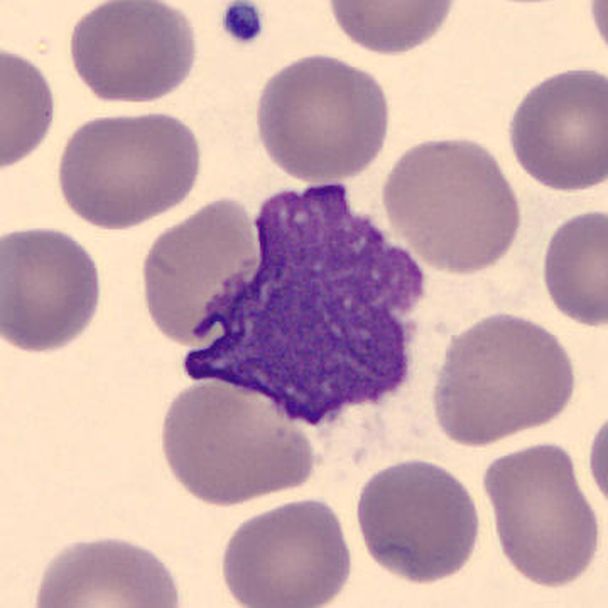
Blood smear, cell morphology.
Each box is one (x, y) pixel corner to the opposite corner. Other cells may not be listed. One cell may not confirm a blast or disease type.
Lysed cell: (182, 180) to (425, 426)